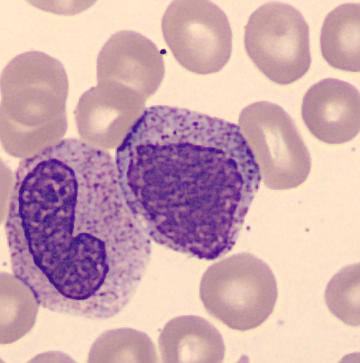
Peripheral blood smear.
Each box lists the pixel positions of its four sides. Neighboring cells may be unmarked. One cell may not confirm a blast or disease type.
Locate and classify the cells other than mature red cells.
Metamyelocyte: left=0, top=117, right=140, bottom=325
Myelocyte: left=114, top=104, right=260, bottom=262